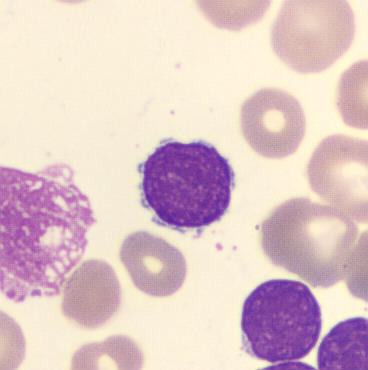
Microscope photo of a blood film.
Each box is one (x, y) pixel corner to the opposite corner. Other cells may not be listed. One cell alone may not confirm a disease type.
(2, 139) to (65, 308): lysed cell
(136, 134) to (237, 234): follicular lymphoma cell